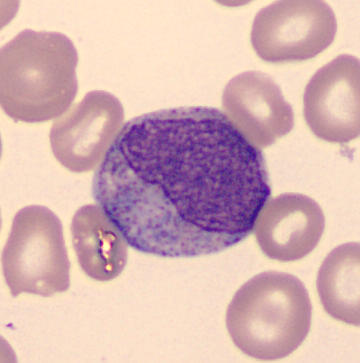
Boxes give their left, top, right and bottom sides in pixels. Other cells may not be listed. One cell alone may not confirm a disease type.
Peripheral blood smear.
Myelocyte: left=91, top=101, right=271, bottom=258